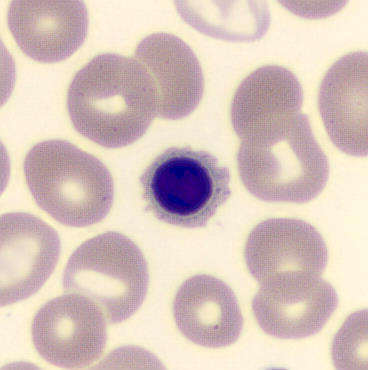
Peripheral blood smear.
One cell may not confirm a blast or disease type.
The cell is an erythroblast.